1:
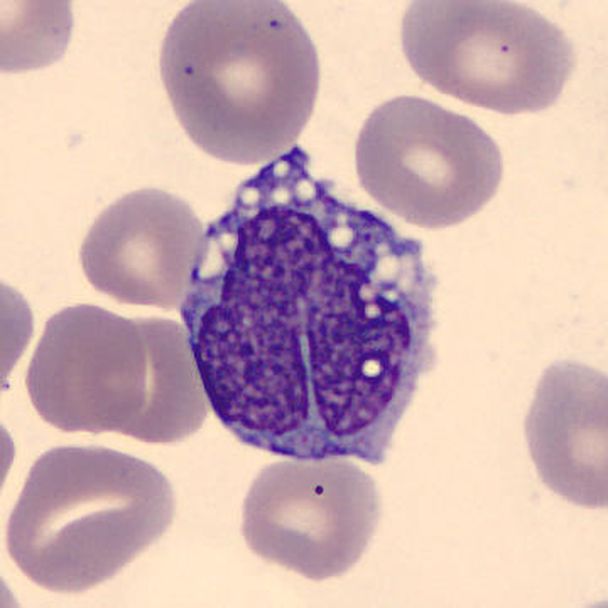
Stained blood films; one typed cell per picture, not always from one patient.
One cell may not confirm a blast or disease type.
Monocyte.
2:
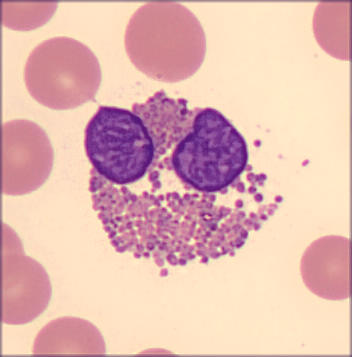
Eosinophil.
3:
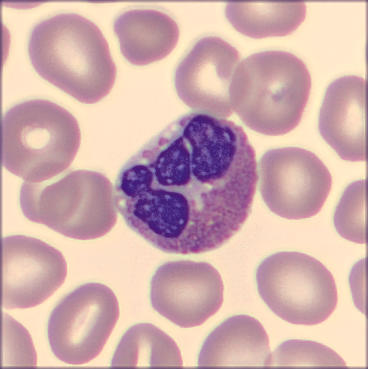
Eosinophil.
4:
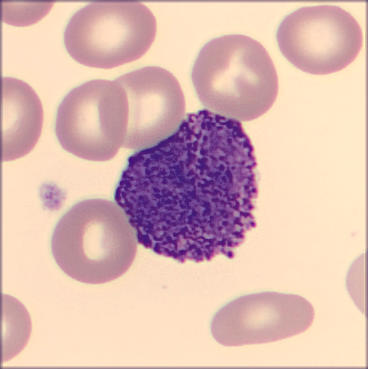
Basophil.